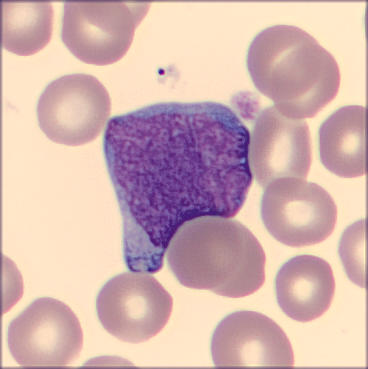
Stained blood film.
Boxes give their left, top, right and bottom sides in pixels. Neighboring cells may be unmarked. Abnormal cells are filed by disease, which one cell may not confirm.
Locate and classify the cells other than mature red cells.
Myeloblast: left=101, top=99, right=253, bottom=274